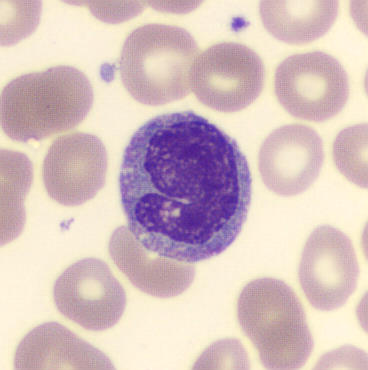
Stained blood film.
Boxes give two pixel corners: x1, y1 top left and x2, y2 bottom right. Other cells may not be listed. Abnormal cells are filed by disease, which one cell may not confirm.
x1=114 y1=109 x2=256 y2=264: monocyte